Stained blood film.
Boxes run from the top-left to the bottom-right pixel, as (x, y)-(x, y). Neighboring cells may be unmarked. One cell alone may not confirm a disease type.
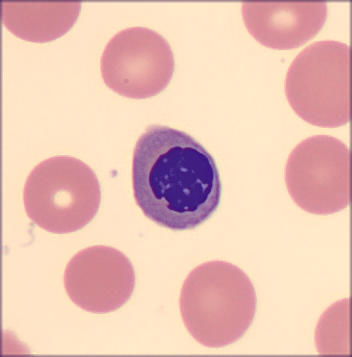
Erythroblast: (130, 124)-(222, 231)